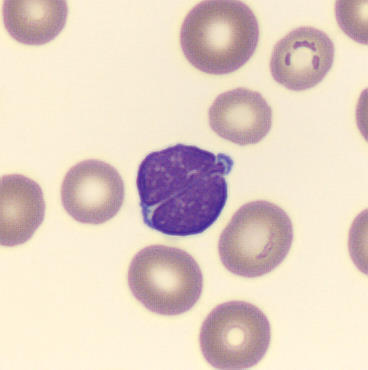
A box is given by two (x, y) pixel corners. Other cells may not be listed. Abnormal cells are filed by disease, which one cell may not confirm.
Blood smear, cell morphology.
Follicular lymphoma cell: (133, 140)-(233, 239)